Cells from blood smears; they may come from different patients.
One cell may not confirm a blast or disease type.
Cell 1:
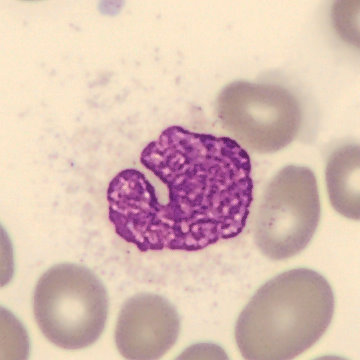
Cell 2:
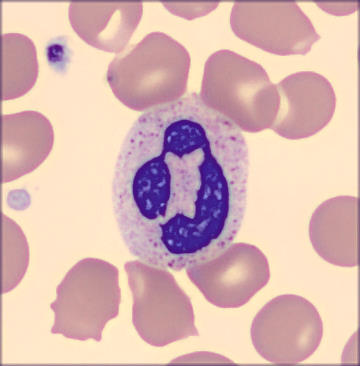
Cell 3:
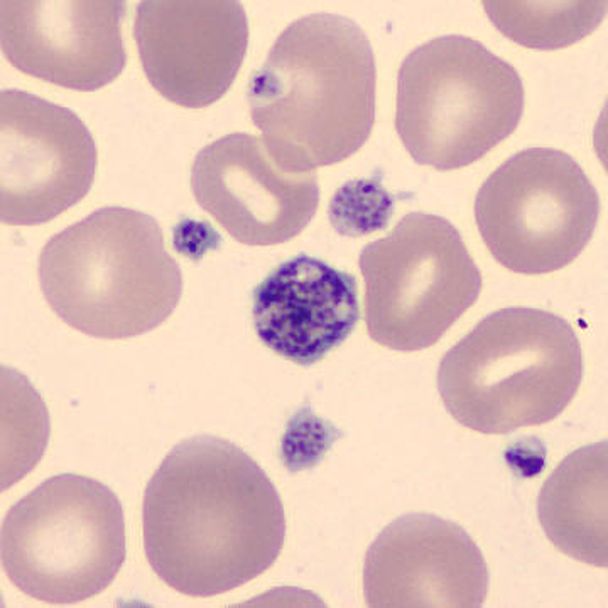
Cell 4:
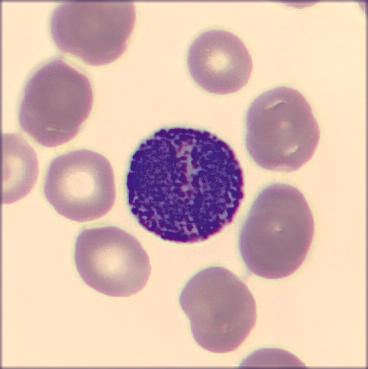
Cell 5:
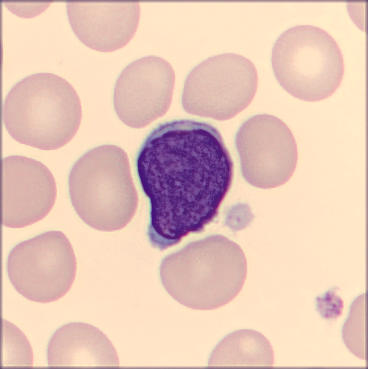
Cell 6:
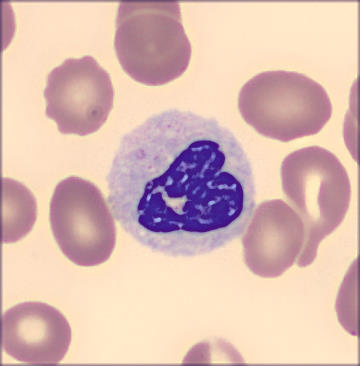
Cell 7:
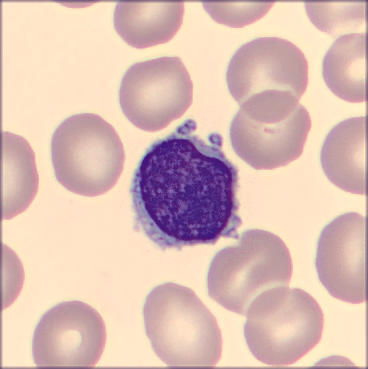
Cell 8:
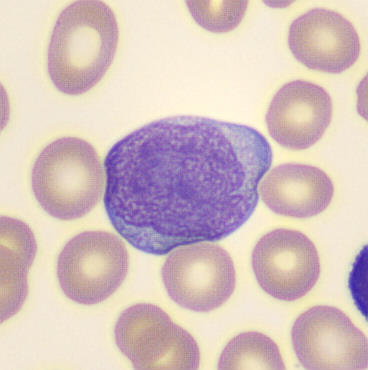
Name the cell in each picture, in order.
Cell 1: lysed cell
Cell 2: neutrophil
Cell 3: giant platelet
Cell 4: basophil
Cell 5: Sézary cell
Cell 6: neutrophil
Cell 7: large granular lymphocyte
Cell 8: undifferentiated blast